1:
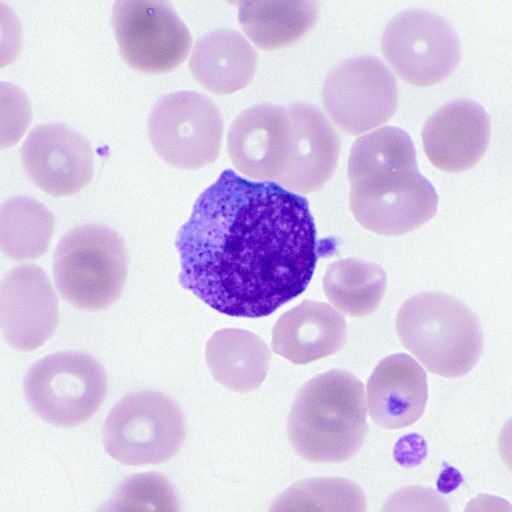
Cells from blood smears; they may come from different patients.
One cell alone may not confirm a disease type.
Promyelocyte.
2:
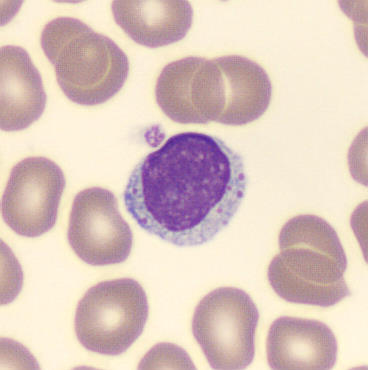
Large granular lymphocyte.
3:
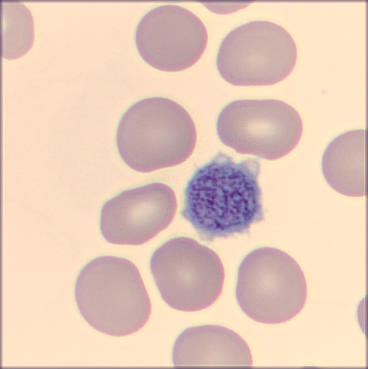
Giant platelet.
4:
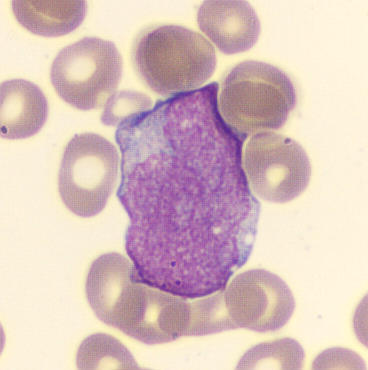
Acute promyelocytic leukemia (AML-M3) cell.
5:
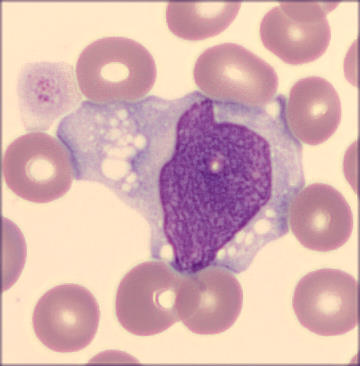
Monocyte.
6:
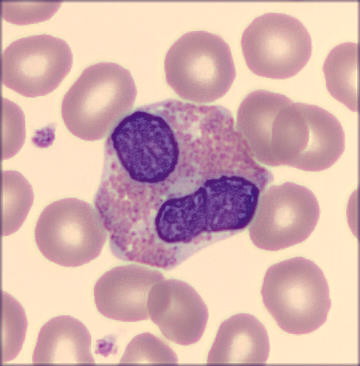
Eosinophil.